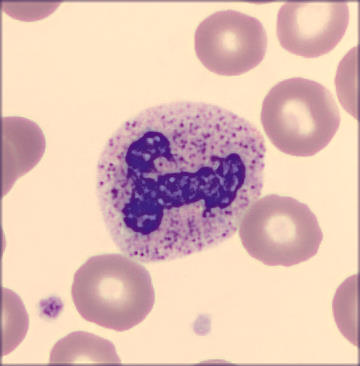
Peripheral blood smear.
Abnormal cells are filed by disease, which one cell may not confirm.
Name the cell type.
Neutrophil.